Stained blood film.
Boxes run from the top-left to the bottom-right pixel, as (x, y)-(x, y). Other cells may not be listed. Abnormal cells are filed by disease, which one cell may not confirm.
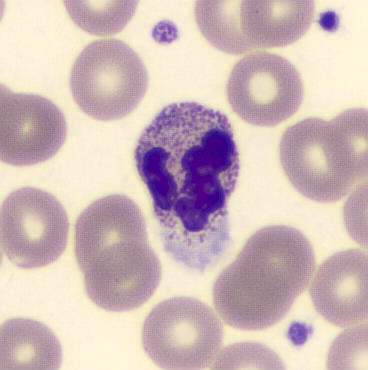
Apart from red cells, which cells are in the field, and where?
Neutrophil: (132, 99)-(244, 274)